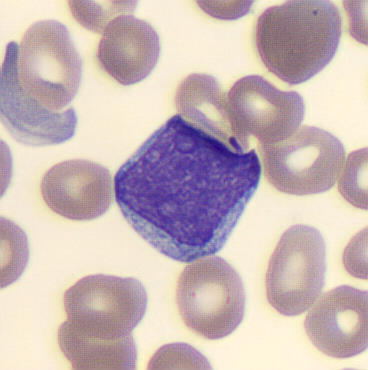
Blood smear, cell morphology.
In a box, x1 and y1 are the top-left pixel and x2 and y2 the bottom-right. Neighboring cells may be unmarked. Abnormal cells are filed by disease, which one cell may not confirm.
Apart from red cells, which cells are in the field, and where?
Undifferentiated blast: x1=109 y1=111 x2=263 y2=264